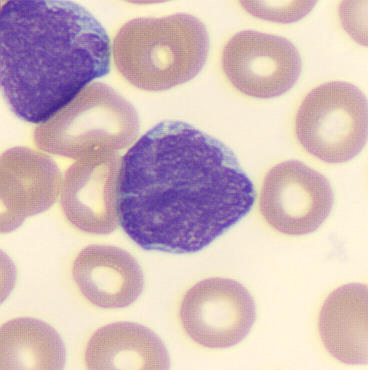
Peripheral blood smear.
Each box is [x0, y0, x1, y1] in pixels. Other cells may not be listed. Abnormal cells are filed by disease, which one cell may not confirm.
Lymphoblast: [0, 0, 113, 123]
Lymphoblast: [105, 118, 258, 258]